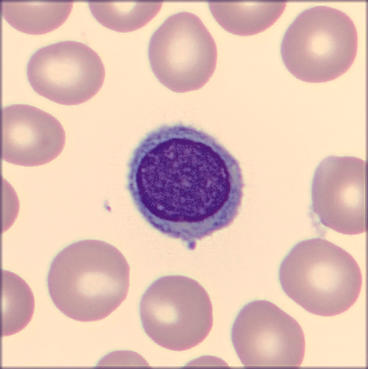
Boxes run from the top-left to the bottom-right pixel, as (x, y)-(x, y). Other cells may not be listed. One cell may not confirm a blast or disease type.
Microscope photo of a blood film.
Lymphocyte: (127, 121)-(244, 241)